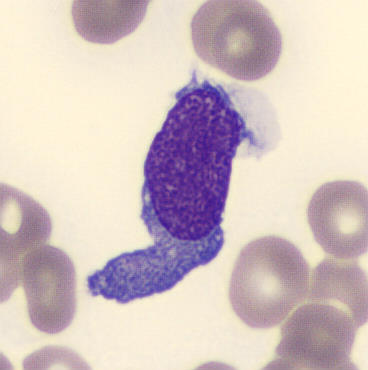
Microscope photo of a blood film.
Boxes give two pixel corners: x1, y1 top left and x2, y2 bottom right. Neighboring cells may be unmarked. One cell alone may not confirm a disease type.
x1=136 y1=75 x2=247 y2=269: undifferentiated blast